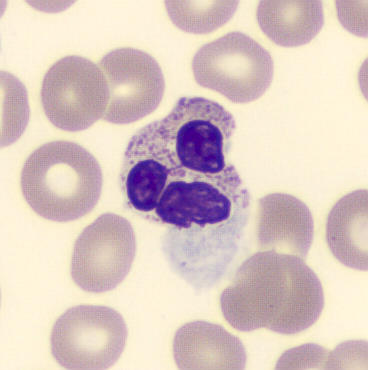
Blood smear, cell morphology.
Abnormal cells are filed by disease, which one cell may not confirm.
The cell is a neutrophil.